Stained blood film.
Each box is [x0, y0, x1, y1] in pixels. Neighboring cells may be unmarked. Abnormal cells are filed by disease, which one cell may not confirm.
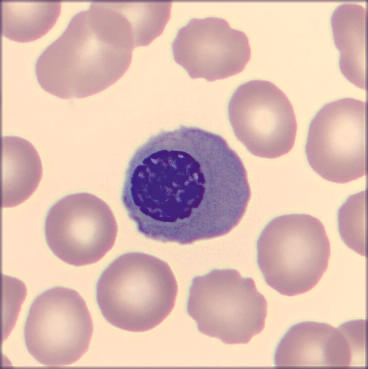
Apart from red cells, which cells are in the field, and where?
Erythroblast: [121, 123, 251, 246]